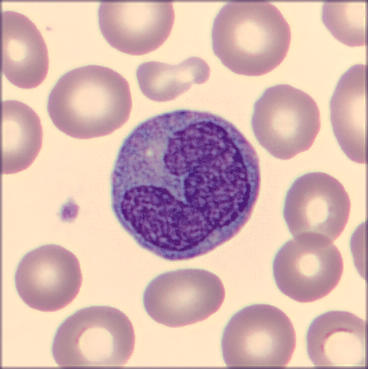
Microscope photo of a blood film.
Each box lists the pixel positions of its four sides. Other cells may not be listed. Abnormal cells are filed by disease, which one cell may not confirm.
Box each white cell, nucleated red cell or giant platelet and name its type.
Monocyte: left=108, top=106, right=262, bottom=260